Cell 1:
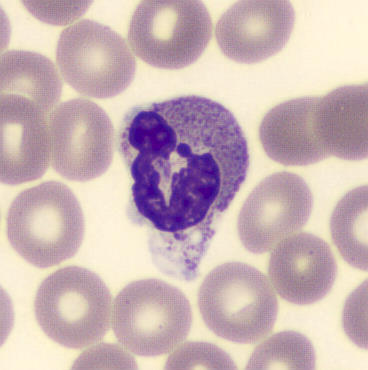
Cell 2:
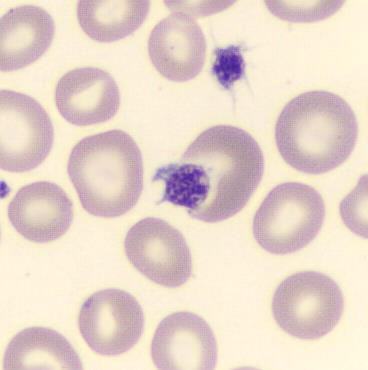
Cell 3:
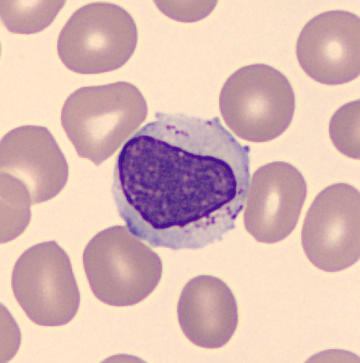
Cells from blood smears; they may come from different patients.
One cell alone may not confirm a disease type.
Cell 1: neutrophil
Cell 2: giant platelet
Cell 3: large granular lymphocyte